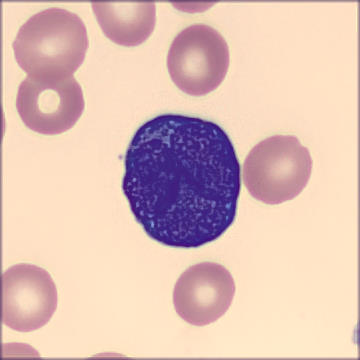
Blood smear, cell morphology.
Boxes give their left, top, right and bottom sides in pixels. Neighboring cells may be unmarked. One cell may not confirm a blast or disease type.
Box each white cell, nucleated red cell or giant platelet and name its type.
Acute promyelocytic leukemia (AML-M3) cell: left=120, top=111, right=243, bottom=251